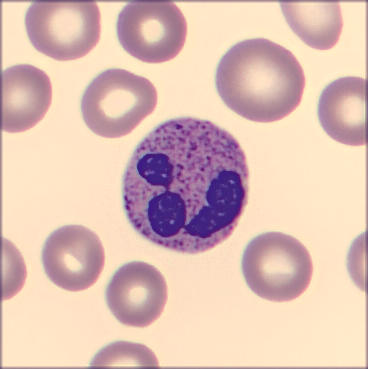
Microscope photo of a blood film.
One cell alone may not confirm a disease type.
Cell type: neutrophil.